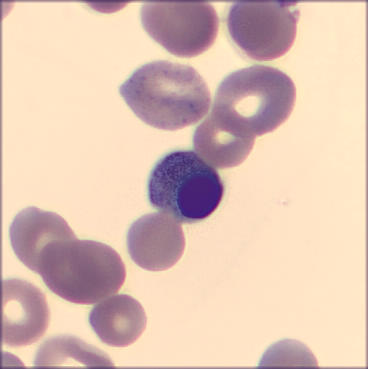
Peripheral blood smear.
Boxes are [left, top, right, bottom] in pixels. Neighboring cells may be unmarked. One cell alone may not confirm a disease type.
Erythroblast: [142, 150, 225, 222]